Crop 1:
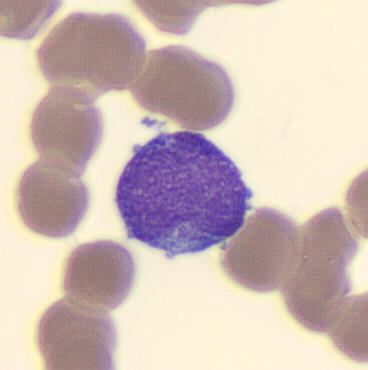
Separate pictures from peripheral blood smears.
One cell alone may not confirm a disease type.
Undifferentiated blast.
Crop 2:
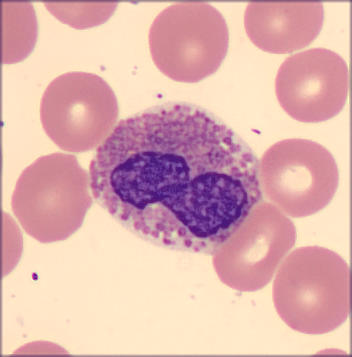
Eosinophil.
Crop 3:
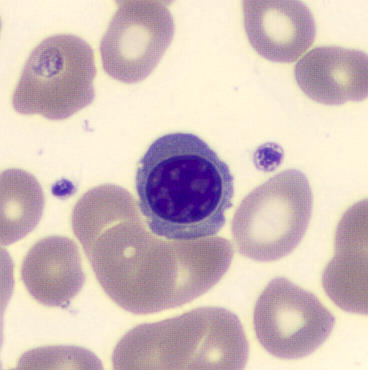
Erythroblast.
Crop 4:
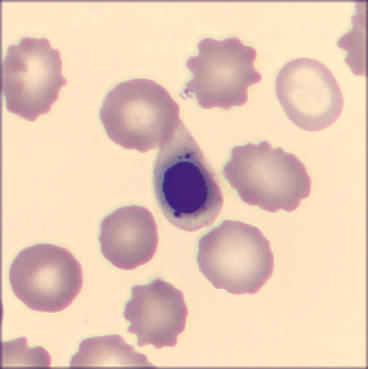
Erythroblast.
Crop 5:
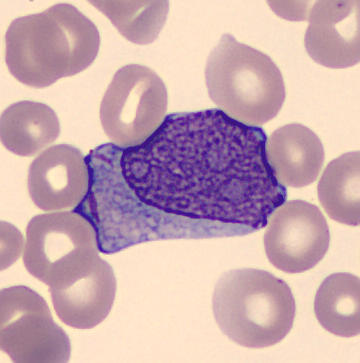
Myeloblast.
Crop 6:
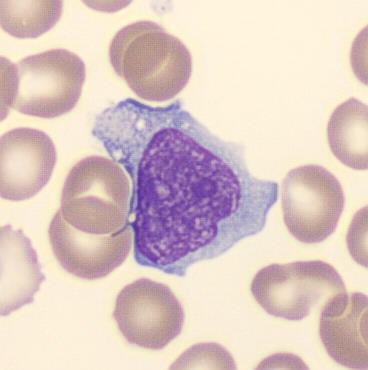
Hyperbasophilic/activated lymphocyte.